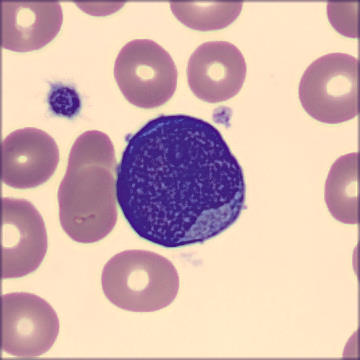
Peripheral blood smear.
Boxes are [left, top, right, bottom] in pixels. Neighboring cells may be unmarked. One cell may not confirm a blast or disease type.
Acute promyelocytic leukemia (AML-M3) cell: [112, 113, 248, 250]